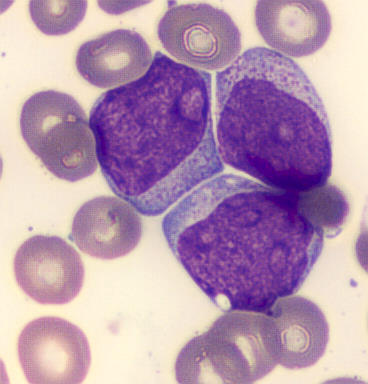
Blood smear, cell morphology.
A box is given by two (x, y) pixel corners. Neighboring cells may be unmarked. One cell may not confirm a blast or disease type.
3 cells are marked: myeloblast (3).
Myeloblast: (84, 49)-(221, 215)
Myeloblast: (159, 160)-(342, 312)
Myeloblast: (212, 27)-(337, 173)